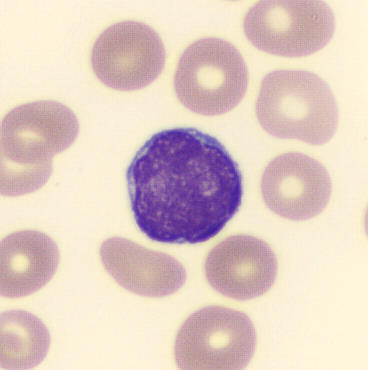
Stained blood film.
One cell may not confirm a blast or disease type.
Classified as a mantle cell lymphoma cell.